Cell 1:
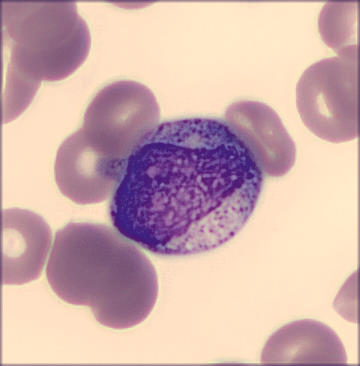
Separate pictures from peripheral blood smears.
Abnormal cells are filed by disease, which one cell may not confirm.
Myelocyte.
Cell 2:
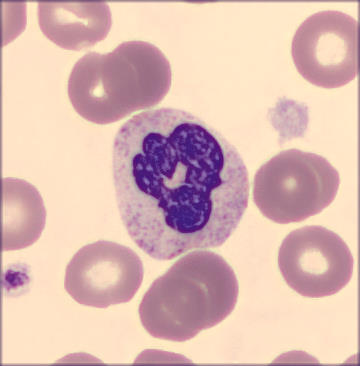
Neutrophil.
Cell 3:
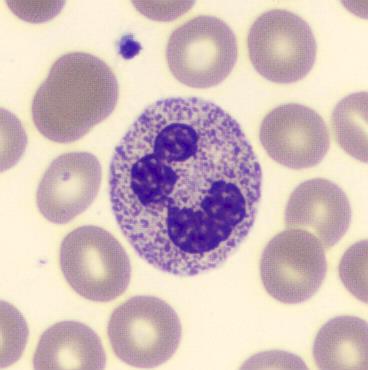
Neutrophil.
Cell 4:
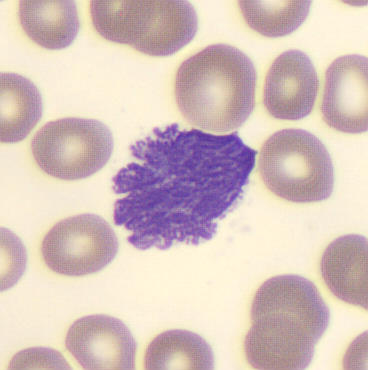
Lysed cell.
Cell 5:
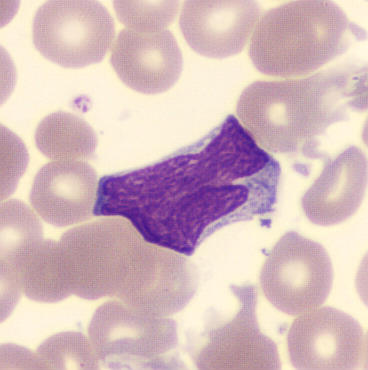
Follicular lymphoma cell.
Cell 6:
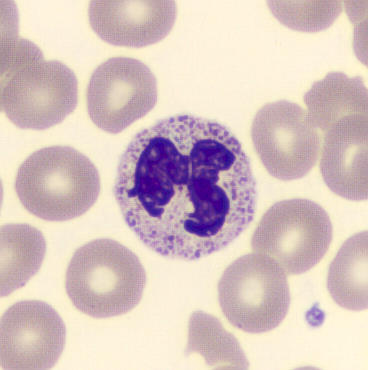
Neutrophil.